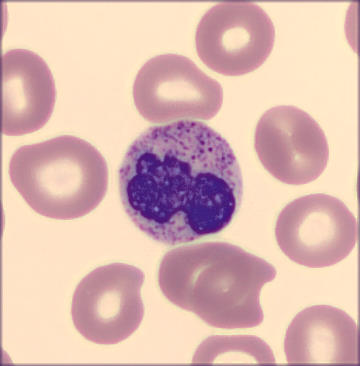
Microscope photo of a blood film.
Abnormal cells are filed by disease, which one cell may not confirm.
Neutrophil.